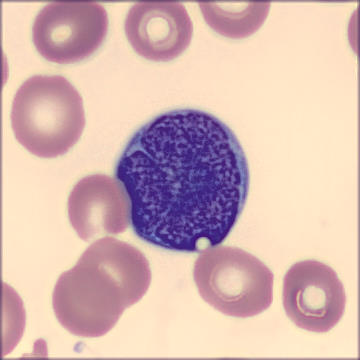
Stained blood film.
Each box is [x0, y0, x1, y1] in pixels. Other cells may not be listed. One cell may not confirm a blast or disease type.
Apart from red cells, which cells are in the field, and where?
Undifferentiated blast: [113, 104, 251, 253]